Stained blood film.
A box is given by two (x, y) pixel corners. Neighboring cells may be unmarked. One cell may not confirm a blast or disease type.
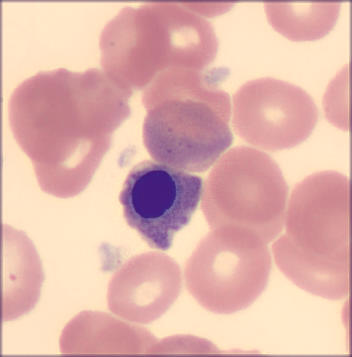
(118, 160)-(202, 248): erythroblast